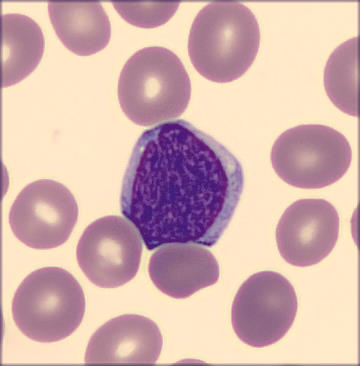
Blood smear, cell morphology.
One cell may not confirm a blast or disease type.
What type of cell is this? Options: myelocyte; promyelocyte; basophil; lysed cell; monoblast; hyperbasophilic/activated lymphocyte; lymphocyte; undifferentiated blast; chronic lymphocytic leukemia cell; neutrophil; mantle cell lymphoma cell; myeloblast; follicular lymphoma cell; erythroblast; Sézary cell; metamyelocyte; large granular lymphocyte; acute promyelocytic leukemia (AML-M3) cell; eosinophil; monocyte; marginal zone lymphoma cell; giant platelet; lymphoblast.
The cell is a follicular lymphoma cell.